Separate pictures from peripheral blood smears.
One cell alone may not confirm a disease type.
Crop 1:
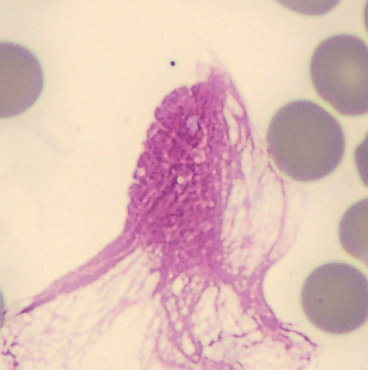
Lysed cell.
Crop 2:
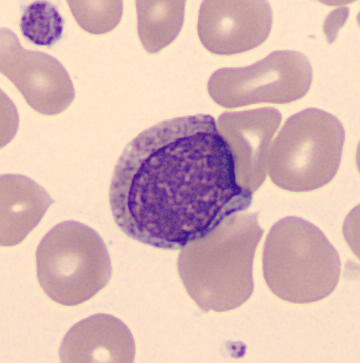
Myelocyte.
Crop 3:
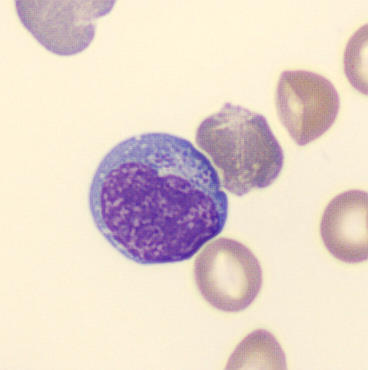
Hyperbasophilic/activated lymphocyte.
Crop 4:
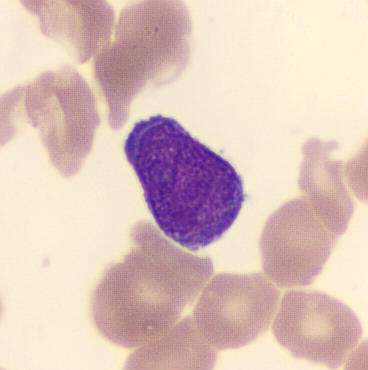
Acute promyelocytic leukemia (AML-M3) cell.